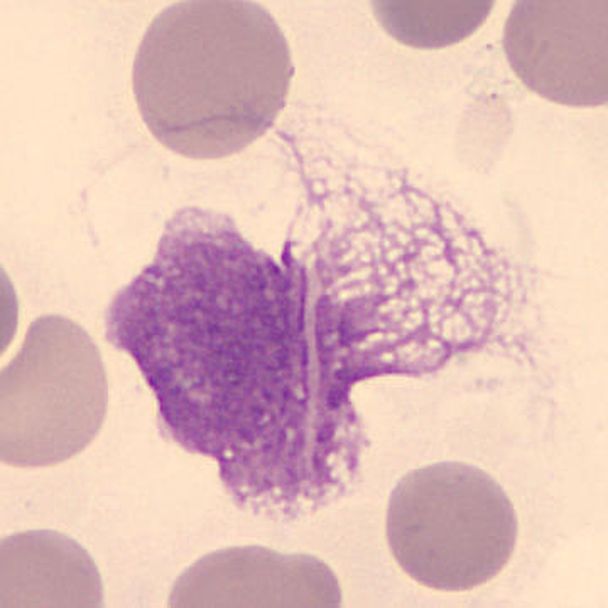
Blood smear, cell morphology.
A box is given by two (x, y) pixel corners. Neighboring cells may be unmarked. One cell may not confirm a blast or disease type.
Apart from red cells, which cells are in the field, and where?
Lysed cell: (131, 189)-(467, 505)